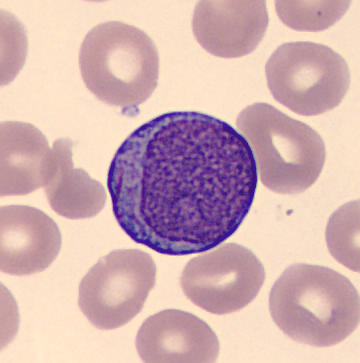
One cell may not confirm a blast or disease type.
Microscope photo of a blood film.
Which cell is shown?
The cell is a monoblast.